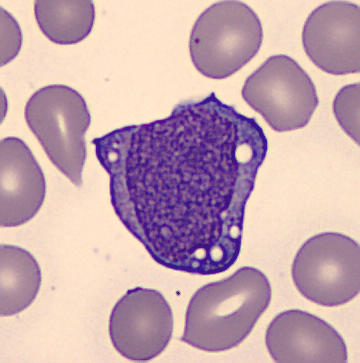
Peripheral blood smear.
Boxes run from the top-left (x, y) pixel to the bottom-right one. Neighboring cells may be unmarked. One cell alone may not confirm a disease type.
(94, 92) to (268, 276): myeloblast